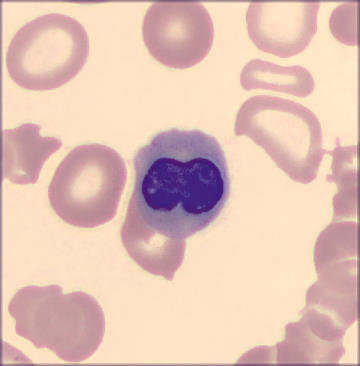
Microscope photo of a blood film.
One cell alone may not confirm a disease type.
Erythroblast.